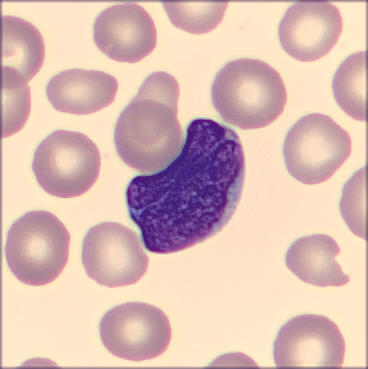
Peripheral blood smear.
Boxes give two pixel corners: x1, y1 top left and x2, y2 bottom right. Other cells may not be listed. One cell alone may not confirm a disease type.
Lymphoblast: x1=124 y1=116 x2=248 y2=256